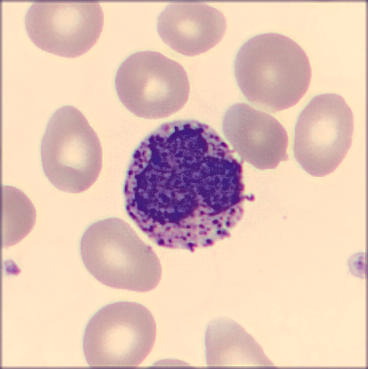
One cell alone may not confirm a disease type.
Peripheral blood smear.
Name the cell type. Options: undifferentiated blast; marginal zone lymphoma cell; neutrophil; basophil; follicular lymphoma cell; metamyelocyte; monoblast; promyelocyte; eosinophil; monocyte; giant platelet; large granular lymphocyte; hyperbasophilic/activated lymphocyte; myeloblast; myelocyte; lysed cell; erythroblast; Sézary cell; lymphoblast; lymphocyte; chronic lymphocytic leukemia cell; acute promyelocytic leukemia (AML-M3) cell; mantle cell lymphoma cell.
Basophil.